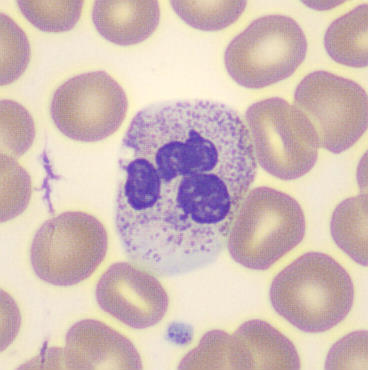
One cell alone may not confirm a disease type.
Blood smear, cell morphology.
Classified as a neutrophil.